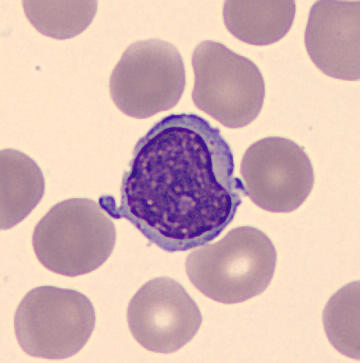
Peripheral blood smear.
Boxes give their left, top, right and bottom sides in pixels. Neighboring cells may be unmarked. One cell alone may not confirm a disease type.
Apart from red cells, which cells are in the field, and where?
Chronic lymphocytic leukemia cell: left=120, top=112, right=238, bottom=254